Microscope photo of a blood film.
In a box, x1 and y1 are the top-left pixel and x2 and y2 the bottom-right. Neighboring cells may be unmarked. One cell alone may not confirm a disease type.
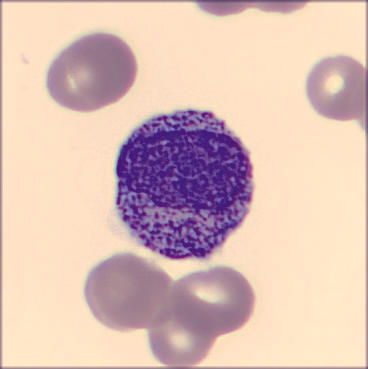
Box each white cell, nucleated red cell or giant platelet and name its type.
Myelocyte: x1=111 y1=105 x2=254 y2=260